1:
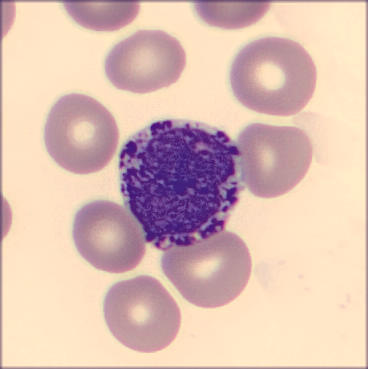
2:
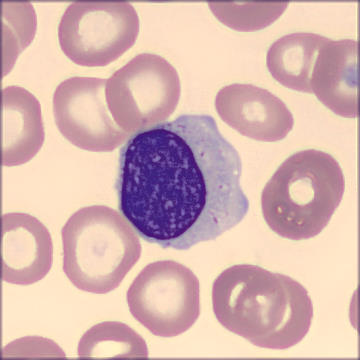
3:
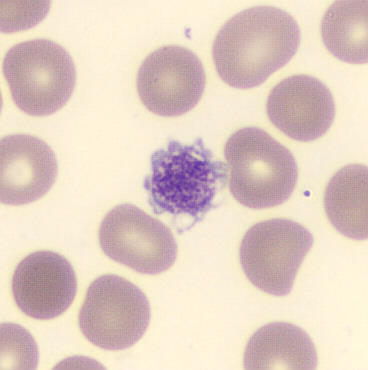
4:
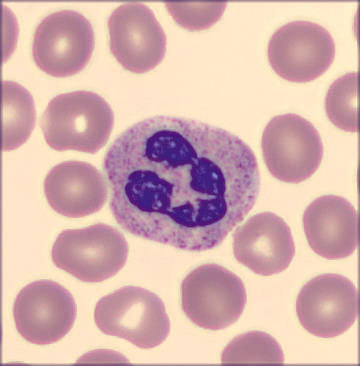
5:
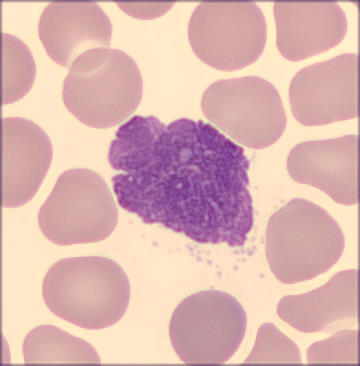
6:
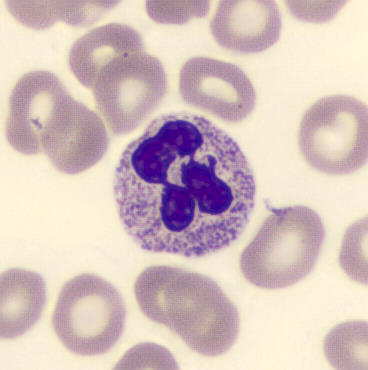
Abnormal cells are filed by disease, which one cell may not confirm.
Cells from blood smears; they may come from different patients.
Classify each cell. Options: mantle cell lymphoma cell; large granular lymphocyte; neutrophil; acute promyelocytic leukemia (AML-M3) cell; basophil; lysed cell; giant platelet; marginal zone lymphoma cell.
1: basophil
2: large granular lymphocyte
3: giant platelet
4: neutrophil
5: lysed cell
6: neutrophil